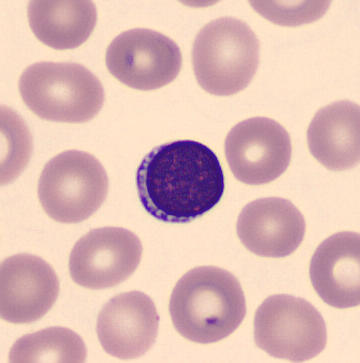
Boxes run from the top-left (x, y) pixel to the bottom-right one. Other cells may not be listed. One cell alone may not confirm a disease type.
Microscope photo of a blood film.
(133, 136) to (224, 224): chronic lymphocytic leukemia cell